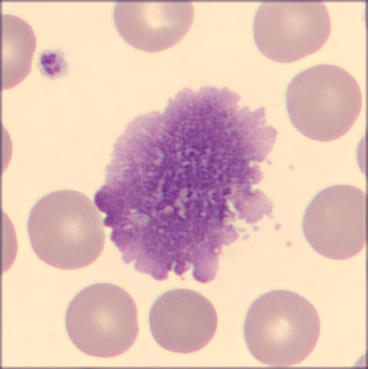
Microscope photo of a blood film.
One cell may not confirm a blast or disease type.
Lysed cell.